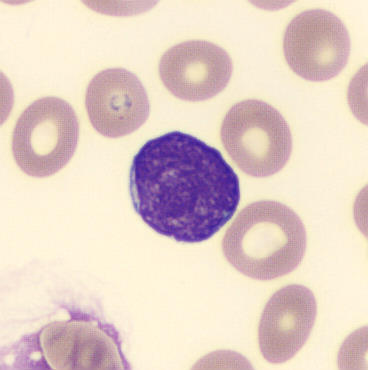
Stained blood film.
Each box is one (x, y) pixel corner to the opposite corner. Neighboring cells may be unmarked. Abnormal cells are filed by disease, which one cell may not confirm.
Mantle cell lymphoma cell: (127, 128) to (241, 244)